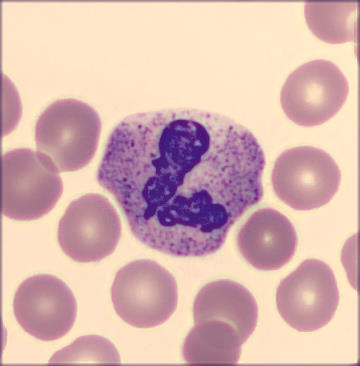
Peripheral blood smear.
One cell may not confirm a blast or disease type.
Neutrophil.